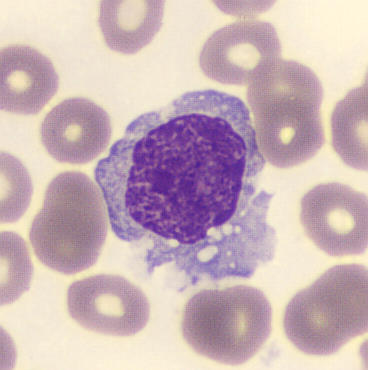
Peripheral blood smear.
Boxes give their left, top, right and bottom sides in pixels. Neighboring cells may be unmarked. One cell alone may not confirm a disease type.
Monocyte: left=94, top=86, right=272, bottom=296